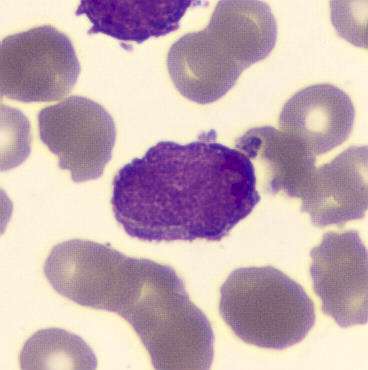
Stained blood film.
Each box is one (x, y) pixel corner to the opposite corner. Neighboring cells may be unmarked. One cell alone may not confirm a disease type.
(109, 129) to (260, 245): acute promyelocytic leukemia (AML-M3) cell